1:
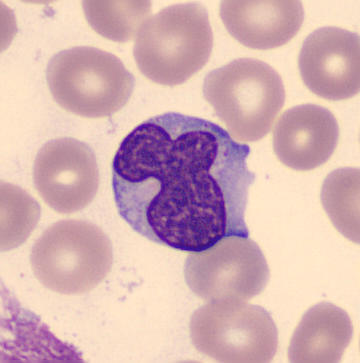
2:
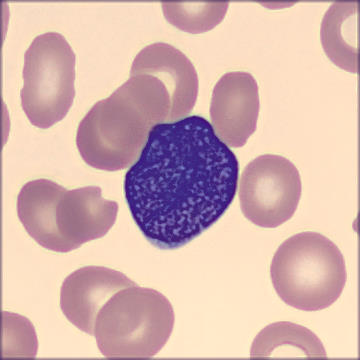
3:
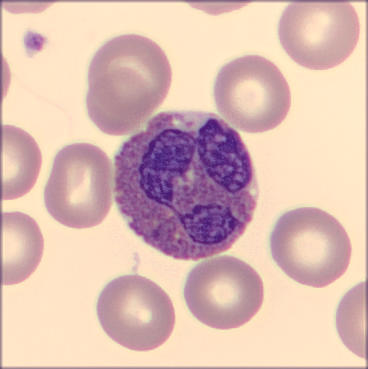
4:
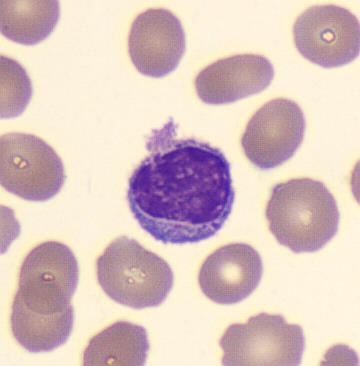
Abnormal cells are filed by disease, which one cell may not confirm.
Stained blood films; one typed cell per picture, not always from one patient.
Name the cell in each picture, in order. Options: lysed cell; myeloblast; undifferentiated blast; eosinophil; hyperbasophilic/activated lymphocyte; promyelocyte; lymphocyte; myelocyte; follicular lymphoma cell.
1: hyperbasophilic/activated lymphocyte
2: undifferentiated blast
3: eosinophil
4: lymphocyte